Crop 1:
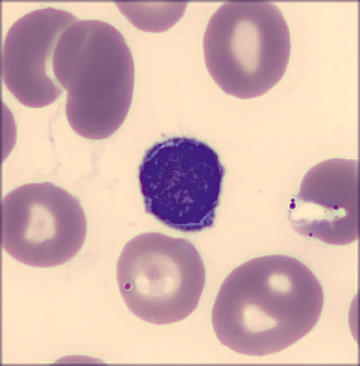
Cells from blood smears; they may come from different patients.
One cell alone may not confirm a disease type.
Follicular lymphoma cell.
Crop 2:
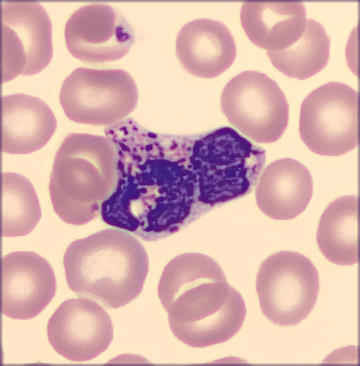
Basophil.